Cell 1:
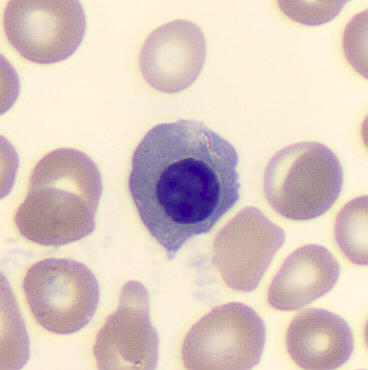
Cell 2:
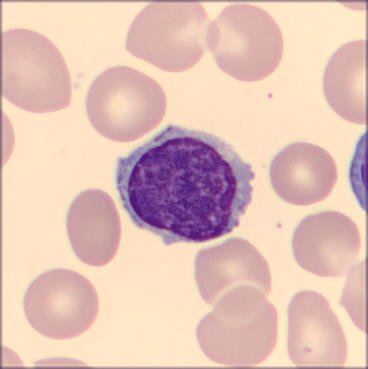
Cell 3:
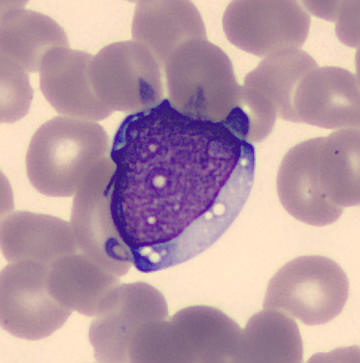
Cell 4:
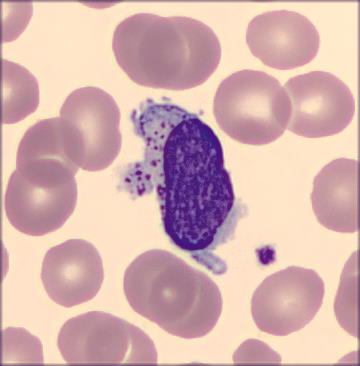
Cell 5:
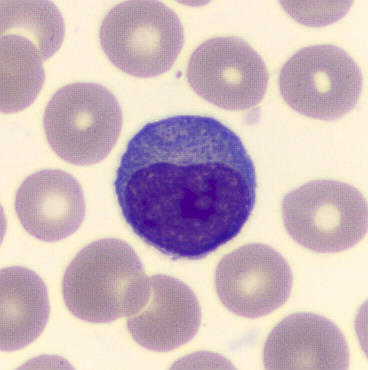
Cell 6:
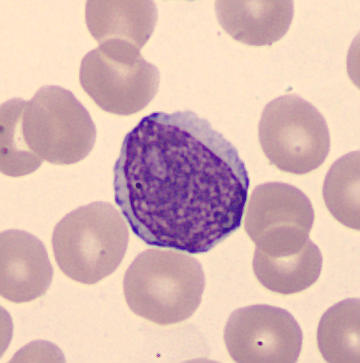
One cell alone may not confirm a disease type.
Separate pictures from peripheral blood smears.
Cell 1: erythroblast
Cell 2: lymphocyte
Cell 3: undifferentiated blast
Cell 4: large granular lymphocyte
Cell 5: hyperbasophilic/activated lymphocyte
Cell 6: mantle cell lymphoma cell